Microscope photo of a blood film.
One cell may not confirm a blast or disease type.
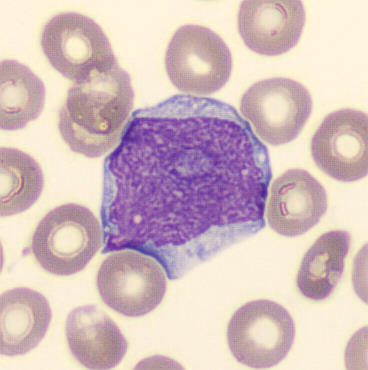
This is an undifferentiated blast.